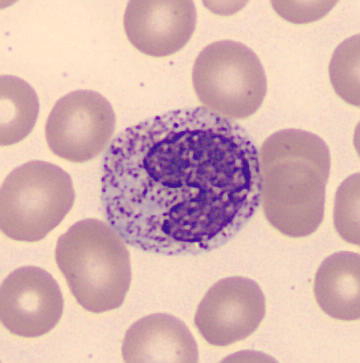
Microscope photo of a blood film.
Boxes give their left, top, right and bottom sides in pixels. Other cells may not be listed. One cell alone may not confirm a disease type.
Metamyelocyte: left=99, top=103, right=263, bottom=256